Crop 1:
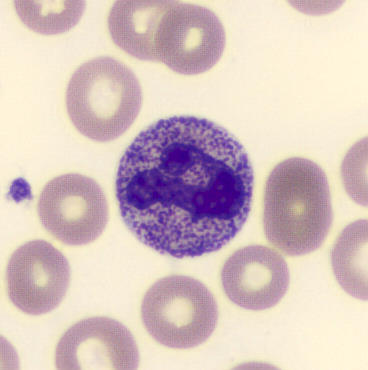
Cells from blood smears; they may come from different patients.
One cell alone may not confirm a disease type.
Neutrophil.
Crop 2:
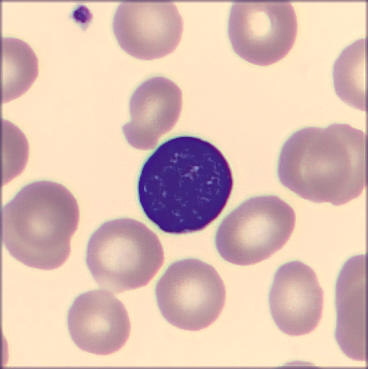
Lymphoblast.
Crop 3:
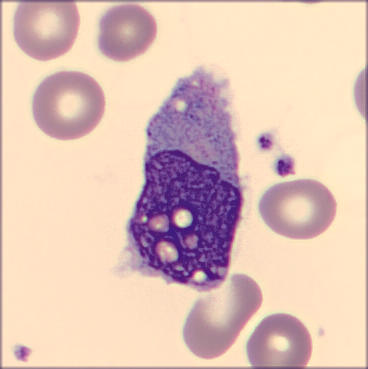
Monocyte.